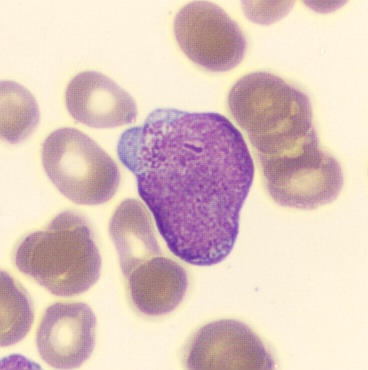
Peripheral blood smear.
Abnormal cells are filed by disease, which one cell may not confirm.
This is an acute promyelocytic leukemia (AML-M3) cell.